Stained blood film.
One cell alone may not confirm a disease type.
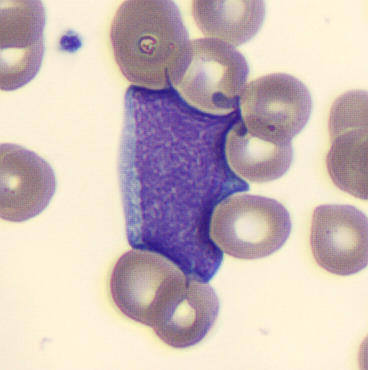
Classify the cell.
Undifferentiated blast.